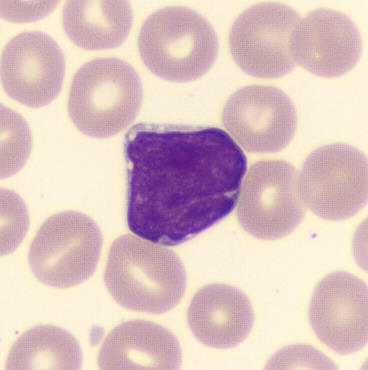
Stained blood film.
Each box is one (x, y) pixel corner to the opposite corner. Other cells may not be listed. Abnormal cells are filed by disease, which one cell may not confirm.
Follicular lymphoma cell: (122, 118) to (248, 247)